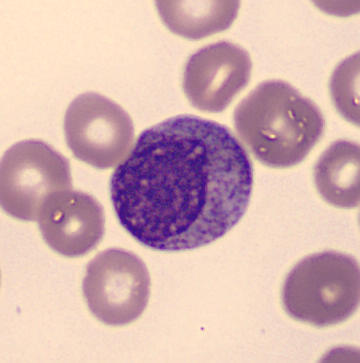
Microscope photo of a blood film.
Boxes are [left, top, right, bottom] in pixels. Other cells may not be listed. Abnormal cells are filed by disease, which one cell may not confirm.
[108, 114, 255, 255]: myelocyte